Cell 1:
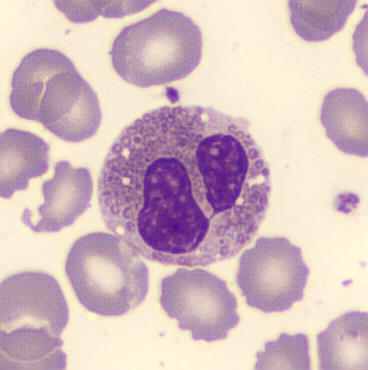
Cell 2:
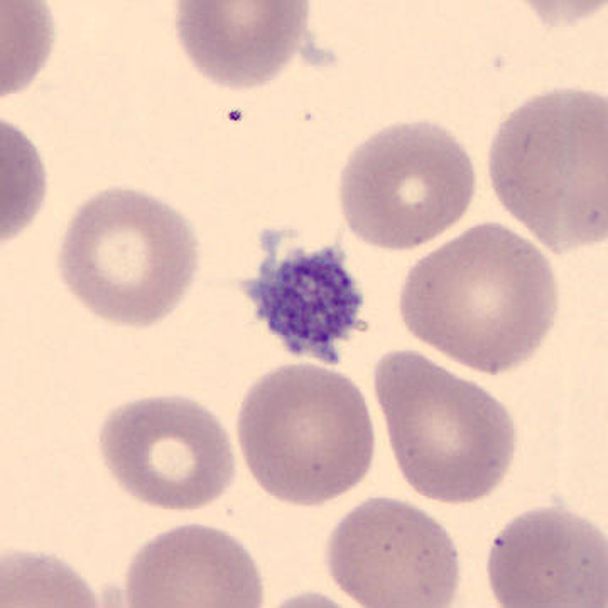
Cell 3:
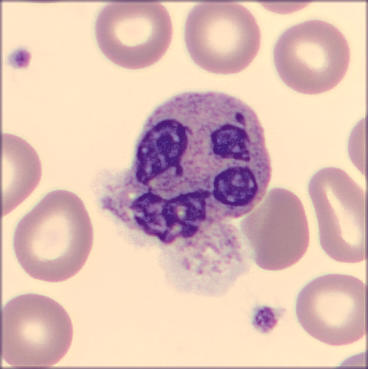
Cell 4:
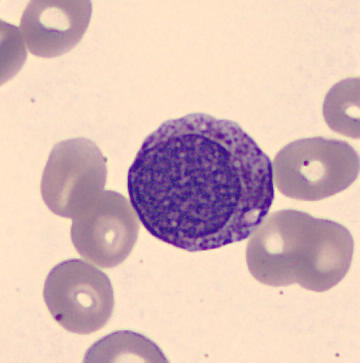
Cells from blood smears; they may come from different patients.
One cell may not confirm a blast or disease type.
Cell 1: eosinophil
Cell 2: giant platelet
Cell 3: neutrophil
Cell 4: acute promyelocytic leukemia (AML-M3) cell